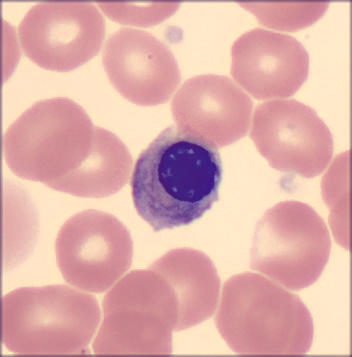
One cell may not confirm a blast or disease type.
Peripheral blood smear.
The cell is an erythroblast.